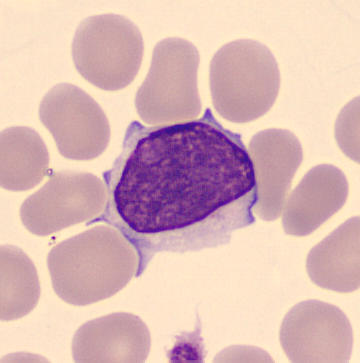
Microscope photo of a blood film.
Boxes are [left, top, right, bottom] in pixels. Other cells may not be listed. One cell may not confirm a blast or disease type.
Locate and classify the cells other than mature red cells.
Marginal zone lymphoma cell: [104, 113, 258, 255]